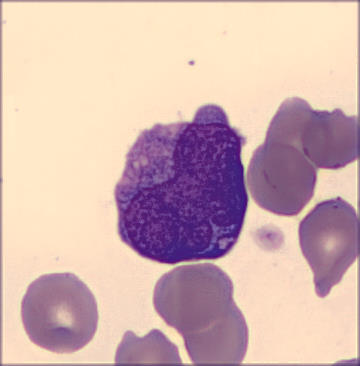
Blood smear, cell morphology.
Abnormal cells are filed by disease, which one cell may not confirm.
Acute promyelocytic leukemia (AML-M3) cell.